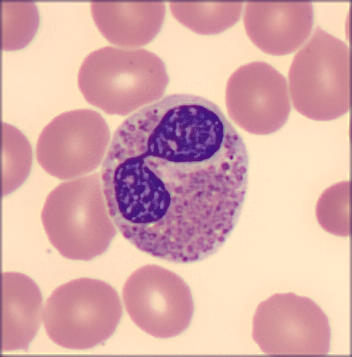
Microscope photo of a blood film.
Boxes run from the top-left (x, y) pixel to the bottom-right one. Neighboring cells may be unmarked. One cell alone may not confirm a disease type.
(100, 92) to (250, 265): eosinophil